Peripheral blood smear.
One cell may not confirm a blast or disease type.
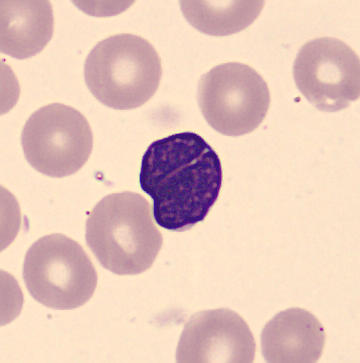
This is a follicular lymphoma cell.